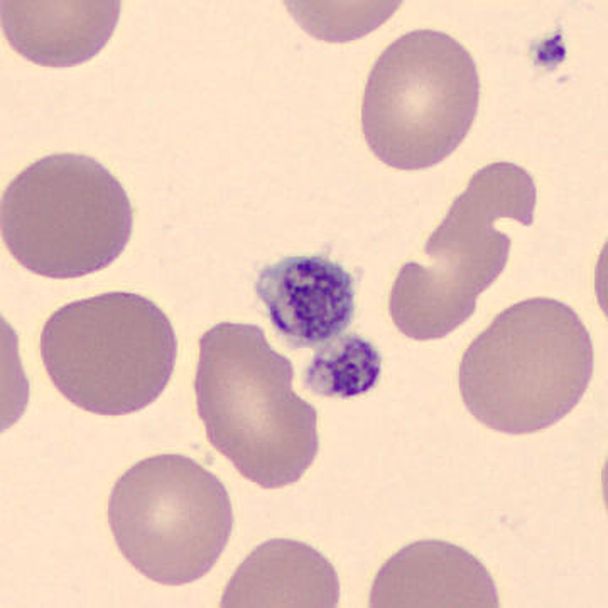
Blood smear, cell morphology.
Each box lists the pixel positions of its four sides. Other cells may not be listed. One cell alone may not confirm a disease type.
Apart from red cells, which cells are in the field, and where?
Giant platelet: left=253, top=257, right=362, bottom=347